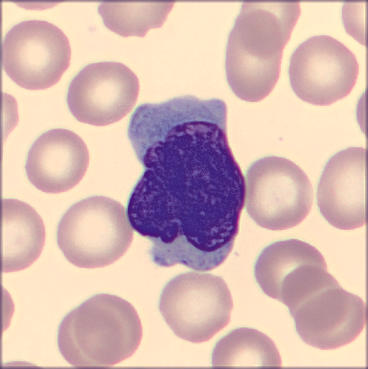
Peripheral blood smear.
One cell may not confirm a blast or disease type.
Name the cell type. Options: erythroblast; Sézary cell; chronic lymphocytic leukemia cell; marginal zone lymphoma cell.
Sézary cell.